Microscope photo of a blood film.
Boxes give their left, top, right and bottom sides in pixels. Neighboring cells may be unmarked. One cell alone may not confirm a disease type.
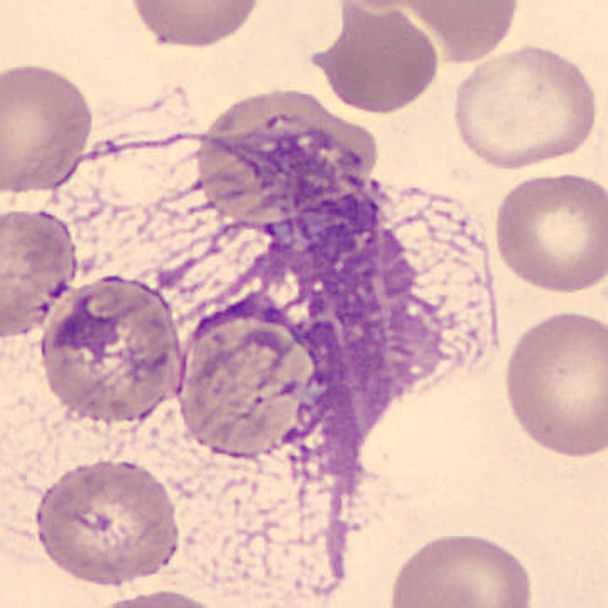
Lysed cell: left=219, top=123, right=521, bottom=545